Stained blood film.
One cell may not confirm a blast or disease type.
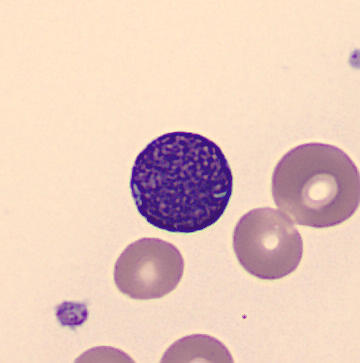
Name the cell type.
This is a monoblast.